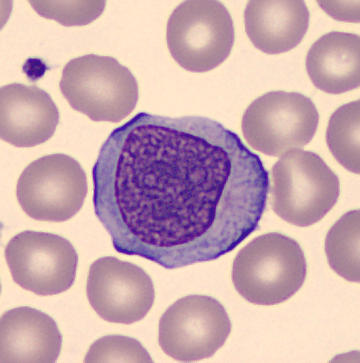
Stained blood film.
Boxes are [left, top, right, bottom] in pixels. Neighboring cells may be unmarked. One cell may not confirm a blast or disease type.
Hyperbasophilic/activated lymphocyte: [87, 109, 268, 270]